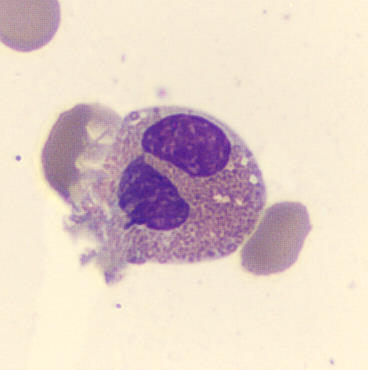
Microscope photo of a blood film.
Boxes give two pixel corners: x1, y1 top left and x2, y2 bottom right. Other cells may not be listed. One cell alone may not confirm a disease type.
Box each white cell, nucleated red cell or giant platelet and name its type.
Eosinophil: x1=59 y1=99 x2=268 y2=279